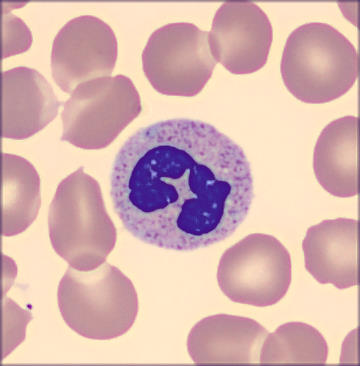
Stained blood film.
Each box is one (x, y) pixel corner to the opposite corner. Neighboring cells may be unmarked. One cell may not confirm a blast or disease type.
(108, 116) to (254, 255): neutrophil